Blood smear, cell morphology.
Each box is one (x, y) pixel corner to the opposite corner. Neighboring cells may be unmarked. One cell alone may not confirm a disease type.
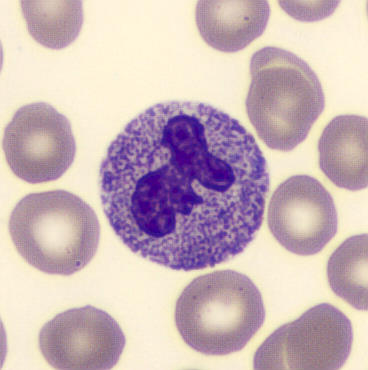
Neutrophil: (95, 97) to (269, 276)